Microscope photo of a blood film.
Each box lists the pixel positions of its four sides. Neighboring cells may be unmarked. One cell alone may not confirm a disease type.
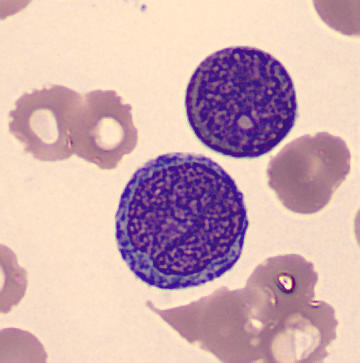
left=110, top=150, right=251, bottom=293: monoblast
left=183, top=42, right=299, bottom=161: monoblast